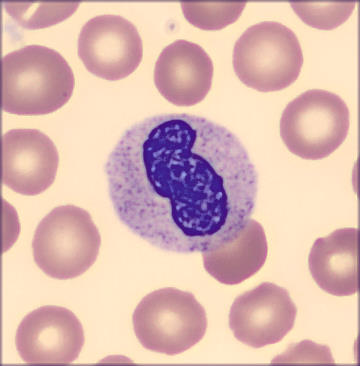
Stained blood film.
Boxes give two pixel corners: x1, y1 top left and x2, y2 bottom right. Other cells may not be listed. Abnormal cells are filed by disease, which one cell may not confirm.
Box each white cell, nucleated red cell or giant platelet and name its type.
Neutrophil: x1=102 y1=112 x2=258 y2=257